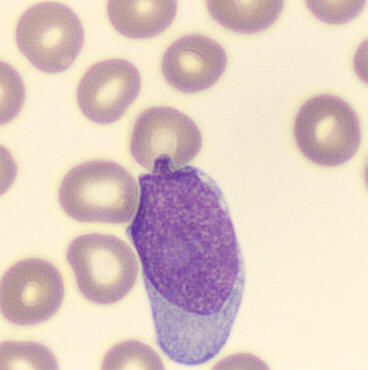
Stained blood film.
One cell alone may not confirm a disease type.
Cell type: undifferentiated blast.